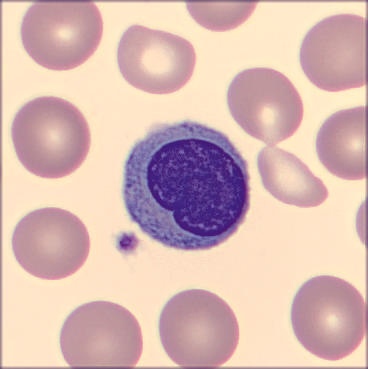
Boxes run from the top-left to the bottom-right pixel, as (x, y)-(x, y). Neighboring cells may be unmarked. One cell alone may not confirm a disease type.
Stained blood film.
Lymphocyte: (120, 118)-(252, 253)